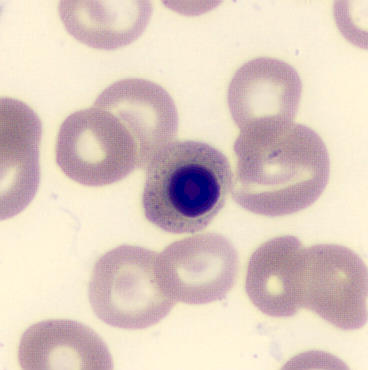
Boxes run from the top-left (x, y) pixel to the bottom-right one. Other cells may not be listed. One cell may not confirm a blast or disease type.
Stained blood film.
Erythroblast: (141, 139) to (232, 235)